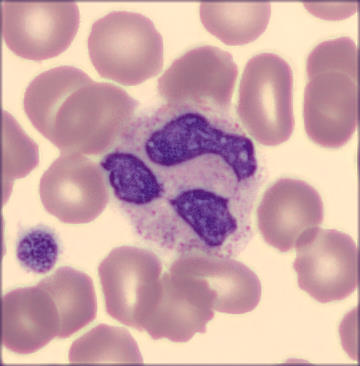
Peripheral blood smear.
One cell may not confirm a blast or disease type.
Neutrophil.